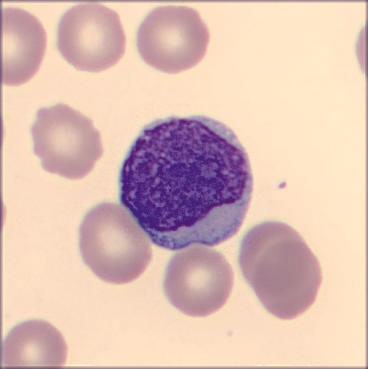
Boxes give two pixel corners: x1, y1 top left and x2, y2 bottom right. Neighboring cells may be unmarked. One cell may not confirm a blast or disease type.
Microscope photo of a blood film.
x1=115 y1=112 x2=254 y2=251: undifferentiated blast